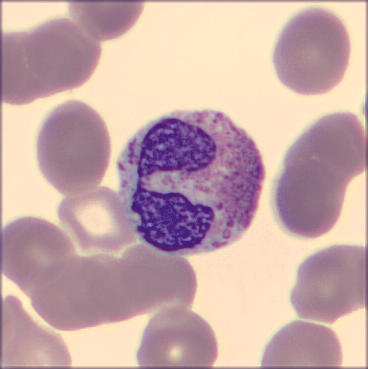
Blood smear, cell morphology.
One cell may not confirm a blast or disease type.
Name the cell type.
Eosinophil.